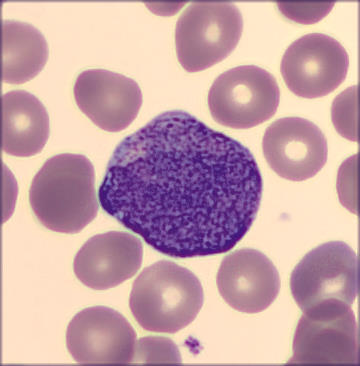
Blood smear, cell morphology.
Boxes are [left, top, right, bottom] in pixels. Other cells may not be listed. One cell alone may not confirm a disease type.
[96, 108, 265, 259]: promyelocyte